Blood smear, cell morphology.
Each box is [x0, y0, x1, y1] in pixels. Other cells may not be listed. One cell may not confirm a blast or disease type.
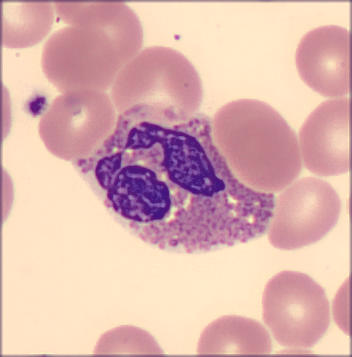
Eosinophil: [73, 103, 273, 257]